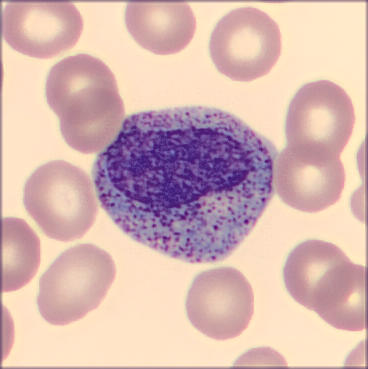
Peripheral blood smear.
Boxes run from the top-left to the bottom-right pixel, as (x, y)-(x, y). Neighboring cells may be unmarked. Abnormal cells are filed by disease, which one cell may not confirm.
Myelocyte: (91, 101)-(273, 266)